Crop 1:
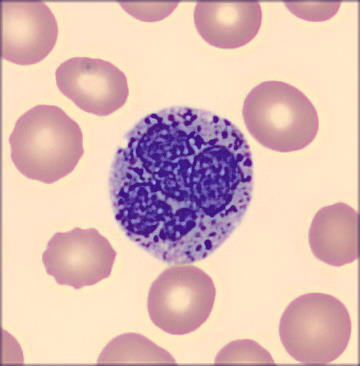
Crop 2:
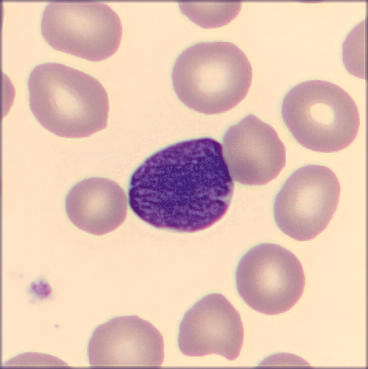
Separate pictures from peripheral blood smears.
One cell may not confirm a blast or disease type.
Crop 1: basophil
Crop 2: follicular lymphoma cell